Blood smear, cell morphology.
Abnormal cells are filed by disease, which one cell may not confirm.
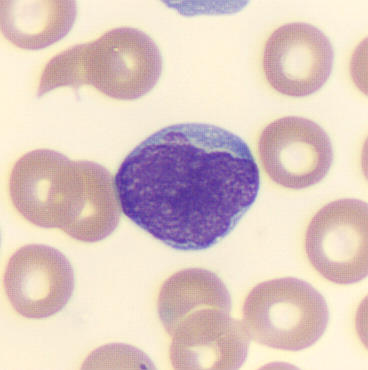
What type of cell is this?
This is a lymphoblast.